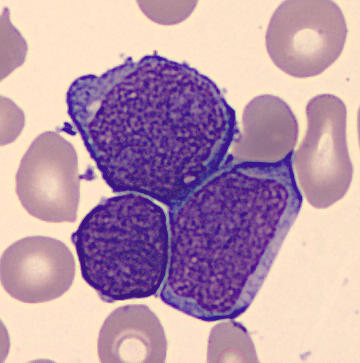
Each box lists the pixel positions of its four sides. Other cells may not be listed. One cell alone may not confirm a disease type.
Microscope photo of a blood film.
3 cells are marked: myeloblast (2) and undifferentiated blast (1).
Myeloblast: left=64, top=51, right=239, bottom=203
Undifferentiated blast: left=71, top=193, right=169, bottom=303
Myeloblast: left=182, top=148, right=272, bottom=323